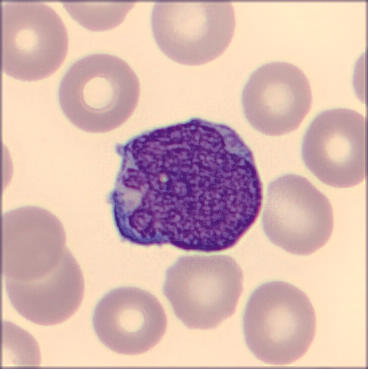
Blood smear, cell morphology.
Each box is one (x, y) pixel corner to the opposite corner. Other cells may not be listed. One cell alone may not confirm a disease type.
(107, 116) to (264, 256): myeloblast